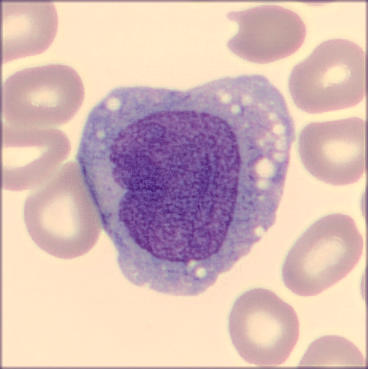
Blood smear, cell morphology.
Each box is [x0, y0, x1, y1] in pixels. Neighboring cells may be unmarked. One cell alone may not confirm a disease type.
Monoblast: [77, 77, 289, 298]